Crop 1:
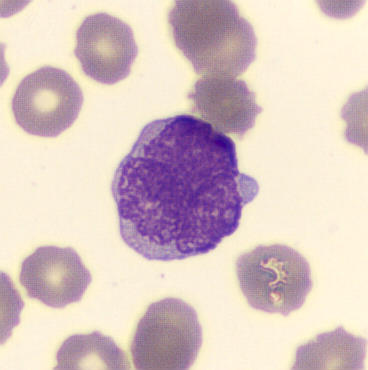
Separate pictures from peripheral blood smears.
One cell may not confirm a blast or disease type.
Acute promyelocytic leukemia (AML-M3) cell.
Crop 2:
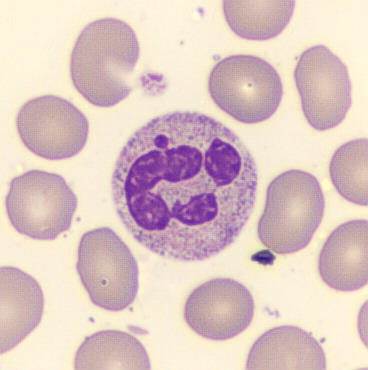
Neutrophil.